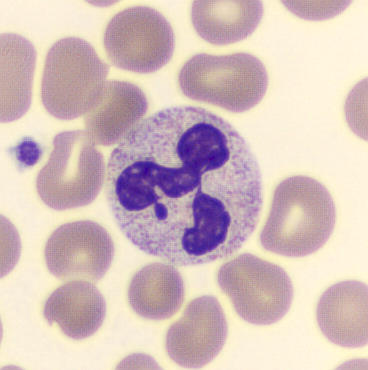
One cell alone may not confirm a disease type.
Microscope photo of a blood film.
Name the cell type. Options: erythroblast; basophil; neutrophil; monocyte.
Neutrophil.